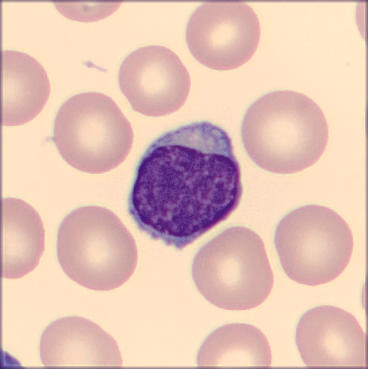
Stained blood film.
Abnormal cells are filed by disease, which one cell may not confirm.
The cell is a lymphocyte.